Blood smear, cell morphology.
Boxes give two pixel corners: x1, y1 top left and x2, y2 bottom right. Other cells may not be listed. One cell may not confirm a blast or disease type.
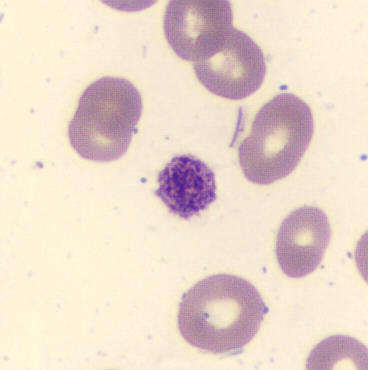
Giant platelet: x1=154 y1=153 x2=218 y2=221